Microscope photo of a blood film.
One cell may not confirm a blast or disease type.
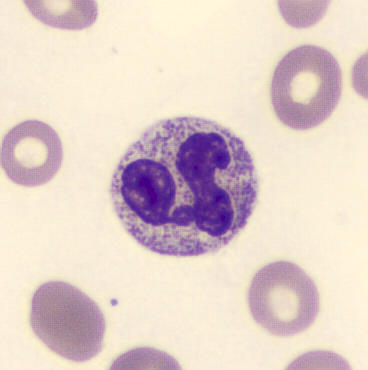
Classified as a neutrophil.